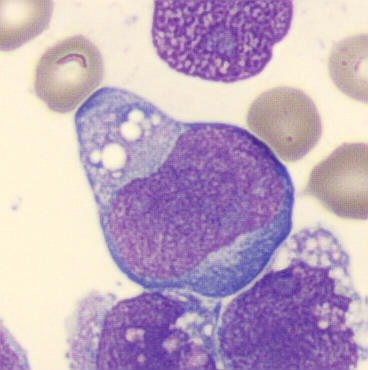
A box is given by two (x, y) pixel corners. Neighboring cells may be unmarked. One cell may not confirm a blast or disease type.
Peripheral blood smear.
(81, 96)-(297, 302): monoblast
(213, 234)-(361, 364): monoblast